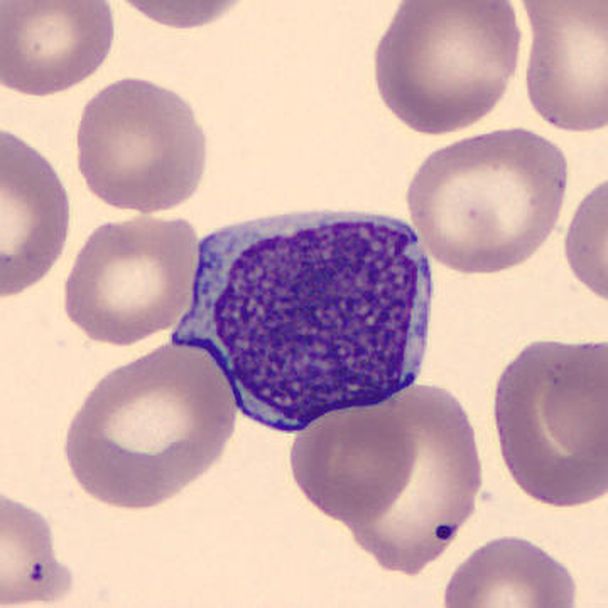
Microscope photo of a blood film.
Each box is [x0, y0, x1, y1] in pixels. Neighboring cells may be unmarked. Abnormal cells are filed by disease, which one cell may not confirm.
[177, 204, 437, 432]: myeloblast